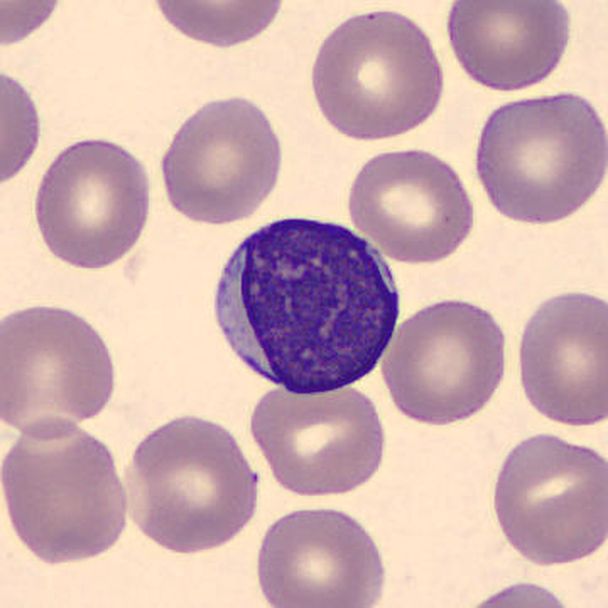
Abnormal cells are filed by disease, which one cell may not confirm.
Blood smear, cell morphology.
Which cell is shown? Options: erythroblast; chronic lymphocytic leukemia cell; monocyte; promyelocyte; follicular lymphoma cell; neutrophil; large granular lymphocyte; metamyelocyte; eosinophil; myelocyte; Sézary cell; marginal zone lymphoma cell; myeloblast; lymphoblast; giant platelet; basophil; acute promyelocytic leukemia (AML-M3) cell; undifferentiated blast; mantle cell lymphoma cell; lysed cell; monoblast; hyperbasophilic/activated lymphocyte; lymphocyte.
The cell is a lymphocyte.